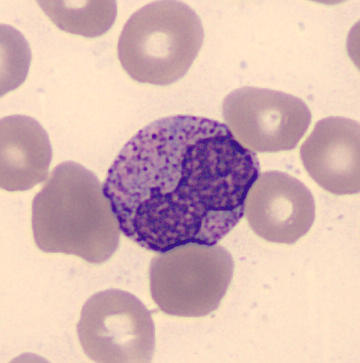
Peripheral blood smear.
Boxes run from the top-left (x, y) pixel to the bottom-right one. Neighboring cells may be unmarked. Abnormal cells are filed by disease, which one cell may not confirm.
(101, 113) to (259, 255): metamyelocyte